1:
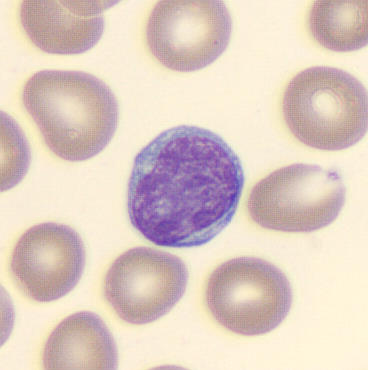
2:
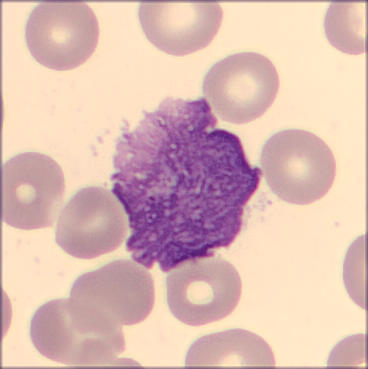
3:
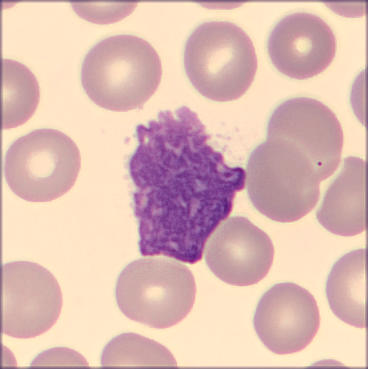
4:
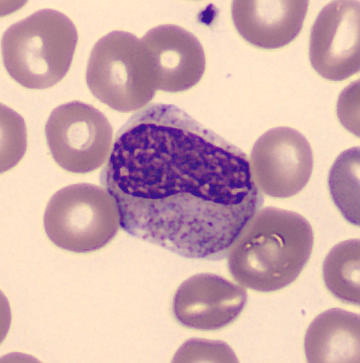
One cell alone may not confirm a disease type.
Stained blood films; one typed cell per picture, not always from one patient.
1: chronic lymphocytic leukemia cell
2: lysed cell
3: lysed cell
4: metamyelocyte